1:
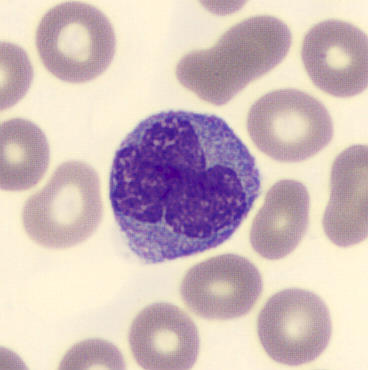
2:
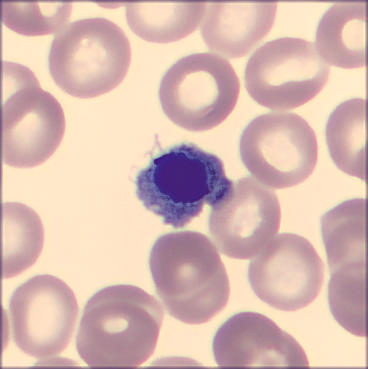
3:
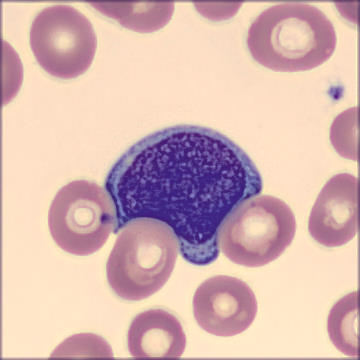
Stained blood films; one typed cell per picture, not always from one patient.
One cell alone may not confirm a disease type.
1: monocyte
2: erythroblast
3: undifferentiated blast